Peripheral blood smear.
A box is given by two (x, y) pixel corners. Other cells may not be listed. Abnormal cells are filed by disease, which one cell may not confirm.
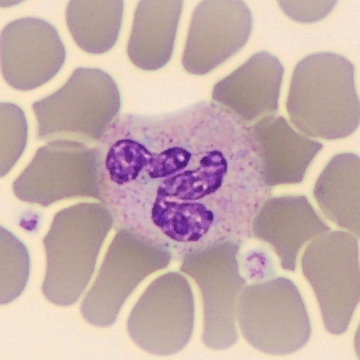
(94, 100)-(273, 262): neutrophil